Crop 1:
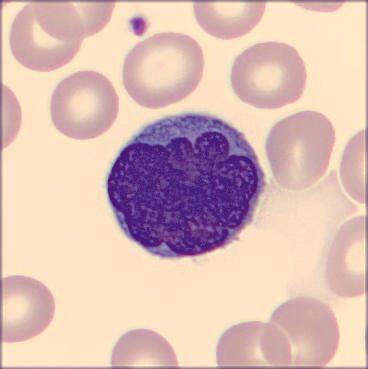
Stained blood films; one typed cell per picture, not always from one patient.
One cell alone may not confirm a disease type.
Sézary cell.
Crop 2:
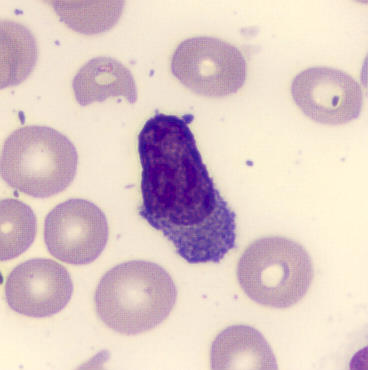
Lymphoblast.
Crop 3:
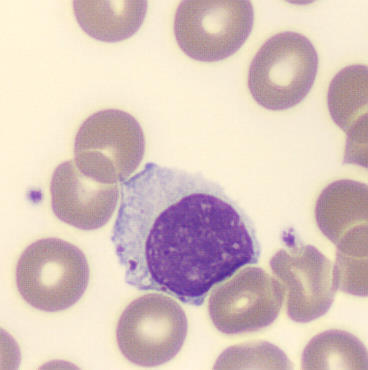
Large granular lymphocyte.
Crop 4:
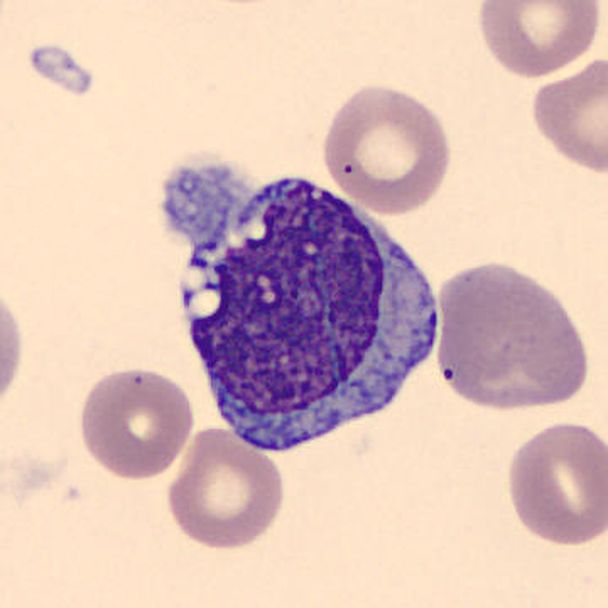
Monoblast.
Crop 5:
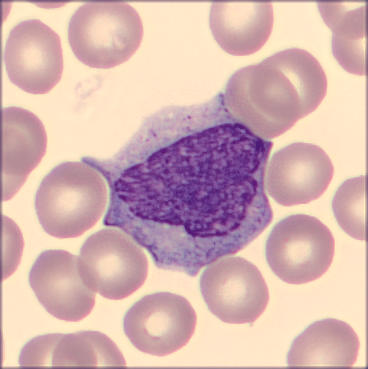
Monocyte.
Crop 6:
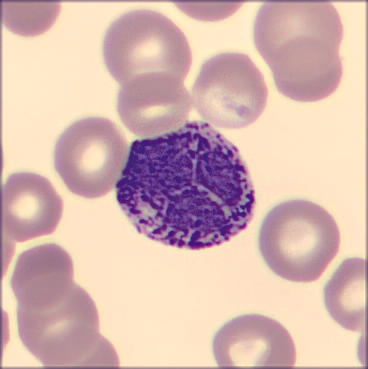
Basophil.